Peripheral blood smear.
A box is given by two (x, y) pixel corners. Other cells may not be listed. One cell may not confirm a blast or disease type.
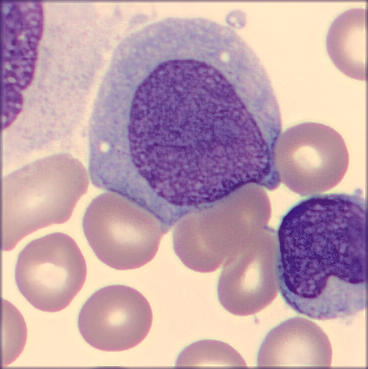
Monoblast: (87, 16)-(278, 224)
Lymphocyte: (250, 186)-(357, 331)